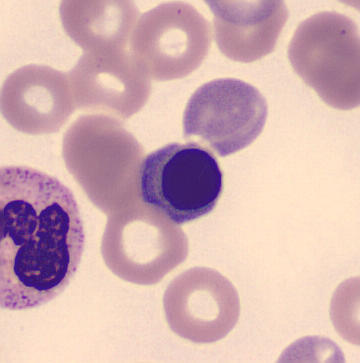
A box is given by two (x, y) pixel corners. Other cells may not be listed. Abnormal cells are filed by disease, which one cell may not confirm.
Microscope photo of a blood film.
Erythroblast: (136, 140)-(225, 223)